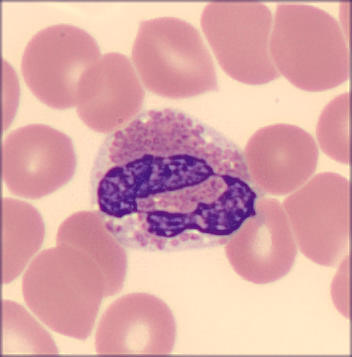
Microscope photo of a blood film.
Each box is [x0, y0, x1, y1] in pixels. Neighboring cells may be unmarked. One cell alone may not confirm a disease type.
Eosinophil: [90, 107, 256, 254]